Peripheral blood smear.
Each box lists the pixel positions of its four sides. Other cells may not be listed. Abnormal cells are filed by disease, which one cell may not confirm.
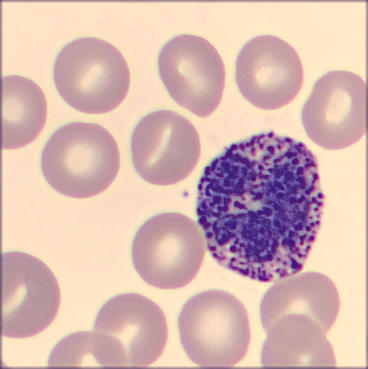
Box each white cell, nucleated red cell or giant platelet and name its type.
Basophil: left=193, top=130, right=328, bottom=283